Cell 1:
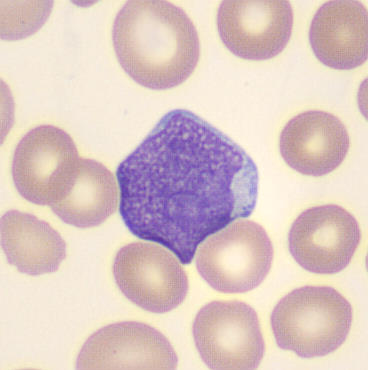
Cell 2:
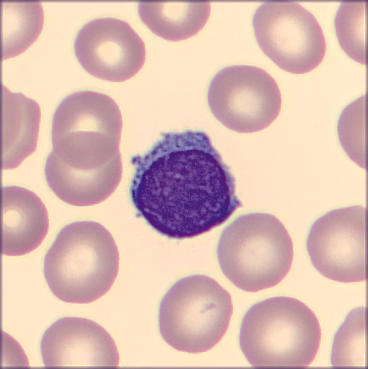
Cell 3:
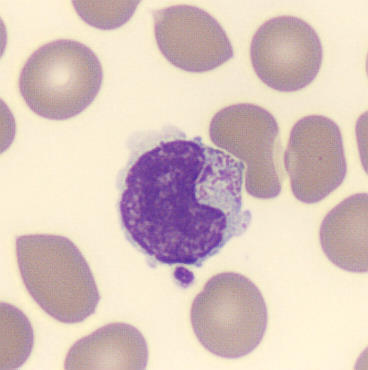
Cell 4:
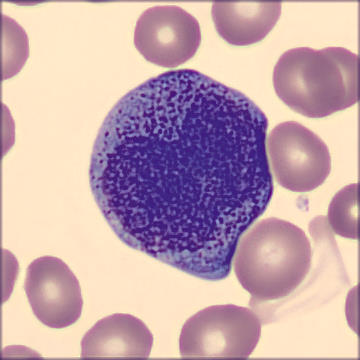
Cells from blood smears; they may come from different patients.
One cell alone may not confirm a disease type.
Cell 1: undifferentiated blast
Cell 2: lymphocyte
Cell 3: large granular lymphocyte
Cell 4: acute promyelocytic leukemia (AML-M3) cell